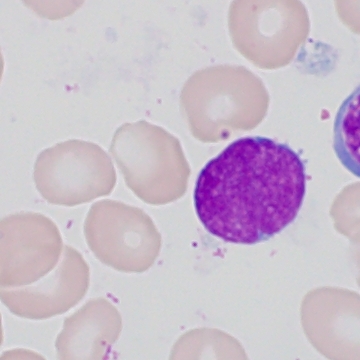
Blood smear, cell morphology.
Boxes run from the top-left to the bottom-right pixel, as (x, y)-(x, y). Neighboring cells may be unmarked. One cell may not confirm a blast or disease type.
(192, 133)-(307, 245): follicular lymphoma cell